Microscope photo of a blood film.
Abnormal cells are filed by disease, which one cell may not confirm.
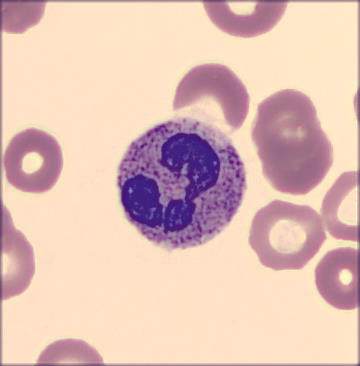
Classified as a neutrophil.